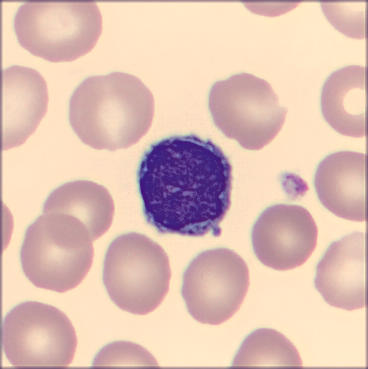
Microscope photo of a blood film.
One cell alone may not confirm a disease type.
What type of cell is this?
Follicular lymphoma cell.